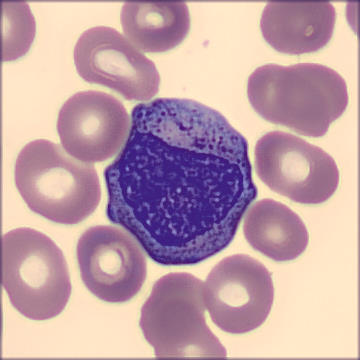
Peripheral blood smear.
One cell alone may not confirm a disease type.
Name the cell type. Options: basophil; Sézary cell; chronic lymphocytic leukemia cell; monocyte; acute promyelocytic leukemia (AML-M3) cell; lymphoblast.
The cell is an acute promyelocytic leukemia (AML-M3) cell.